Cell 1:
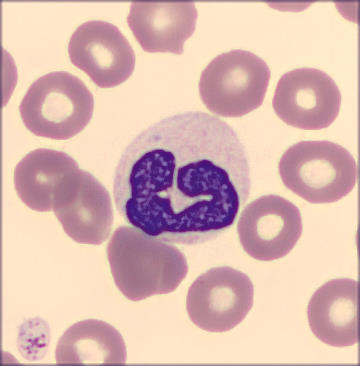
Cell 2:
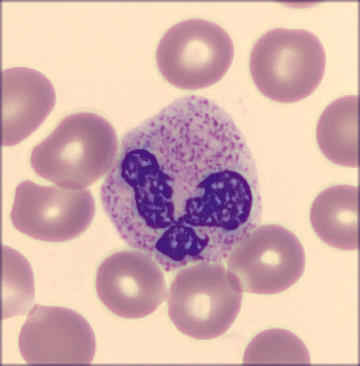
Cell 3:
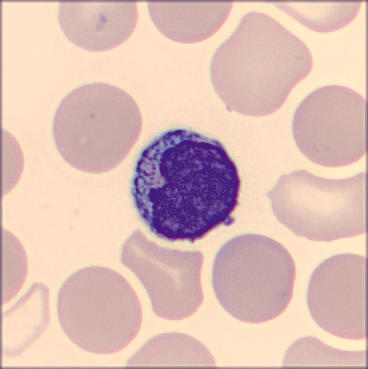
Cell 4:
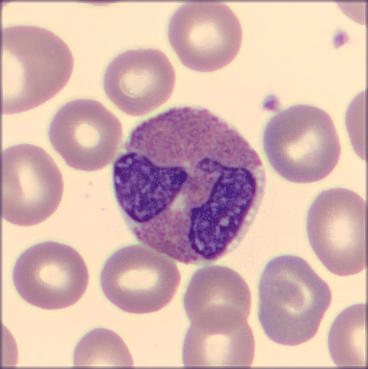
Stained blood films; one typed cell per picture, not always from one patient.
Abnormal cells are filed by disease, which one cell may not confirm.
Cell 1: neutrophil
Cell 2: neutrophil
Cell 3: large granular lymphocyte
Cell 4: eosinophil